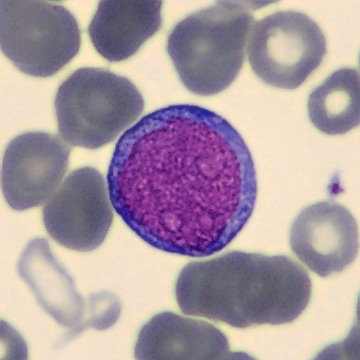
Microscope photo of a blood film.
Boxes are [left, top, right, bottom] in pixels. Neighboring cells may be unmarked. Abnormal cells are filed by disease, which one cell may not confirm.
[104, 103, 260, 258]: undifferentiated blast